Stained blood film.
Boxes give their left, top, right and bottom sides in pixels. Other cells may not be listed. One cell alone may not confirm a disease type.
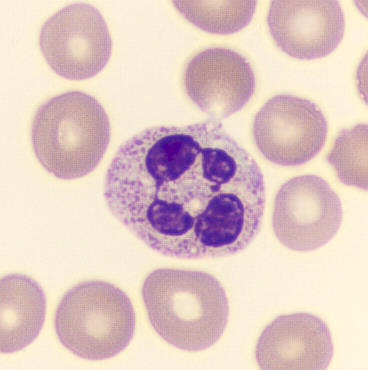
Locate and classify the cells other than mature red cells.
Neutrophil: left=102, top=119, right=267, bottom=262